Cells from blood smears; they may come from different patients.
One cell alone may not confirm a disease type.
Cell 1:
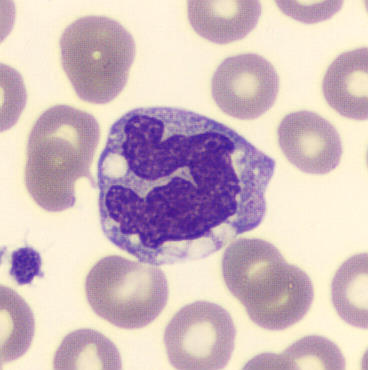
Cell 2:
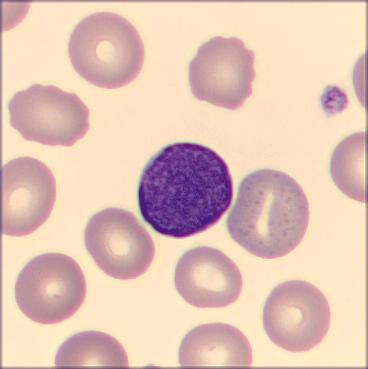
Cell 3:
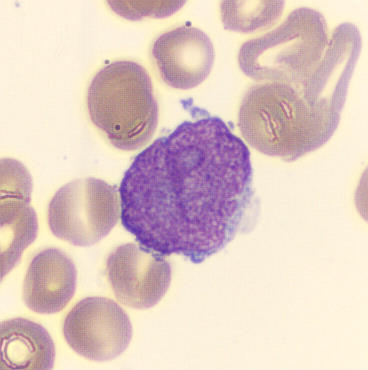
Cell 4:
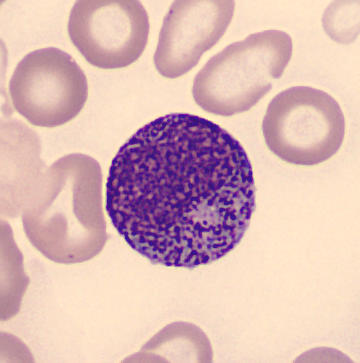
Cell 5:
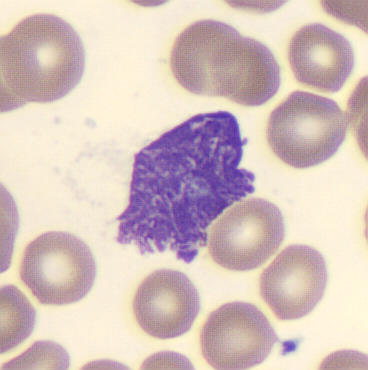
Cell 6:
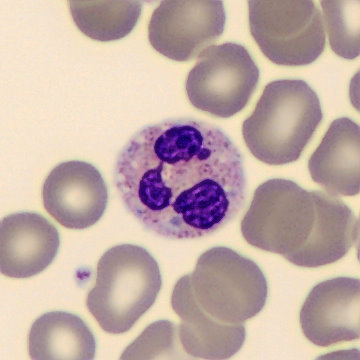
Cell 1: monocyte
Cell 2: follicular lymphoma cell
Cell 3: acute promyelocytic leukemia (AML-M3) cell
Cell 4: promyelocyte
Cell 5: lysed cell
Cell 6: neutrophil